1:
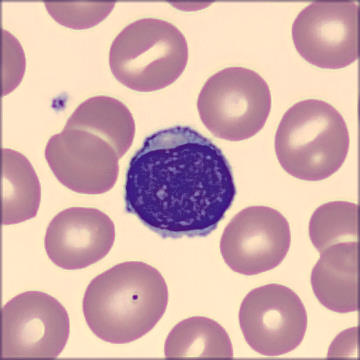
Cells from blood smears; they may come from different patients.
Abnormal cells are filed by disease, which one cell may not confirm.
Chronic lymphocytic leukemia cell.
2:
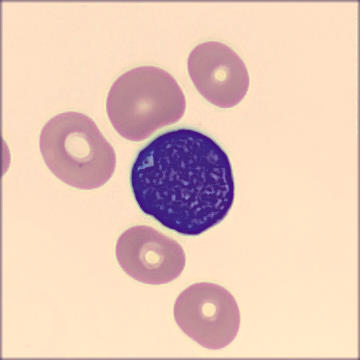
Lymphoblast.
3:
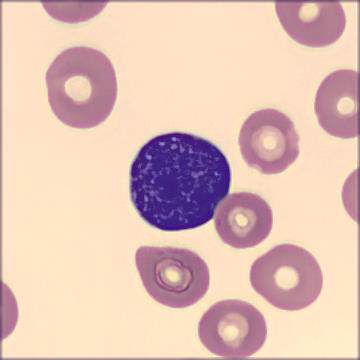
Lymphoblast.
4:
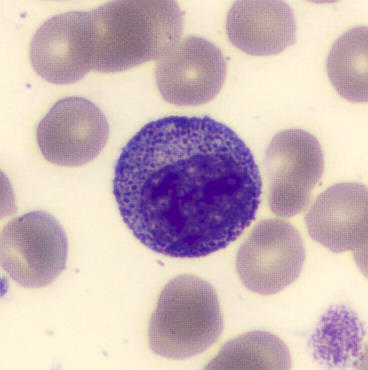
Promyelocyte.